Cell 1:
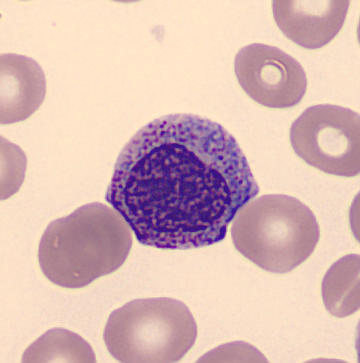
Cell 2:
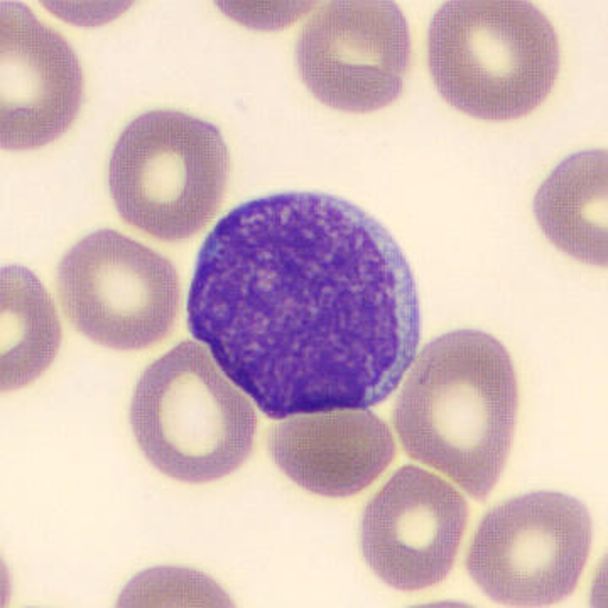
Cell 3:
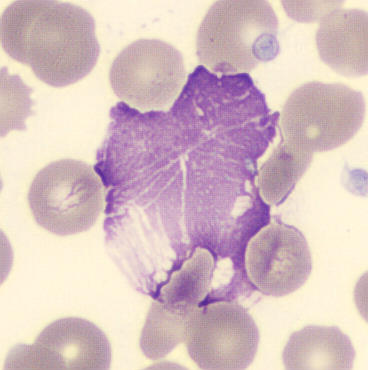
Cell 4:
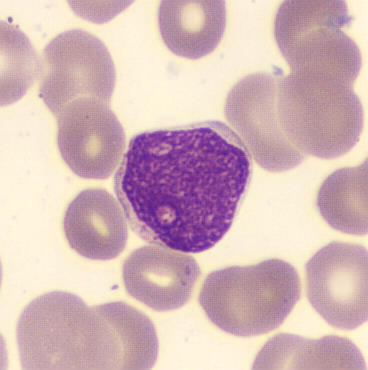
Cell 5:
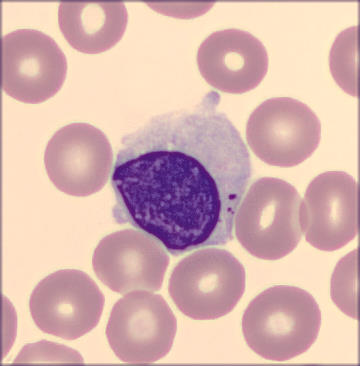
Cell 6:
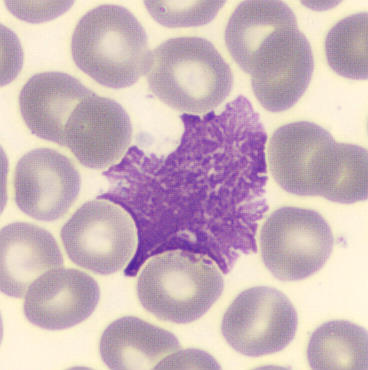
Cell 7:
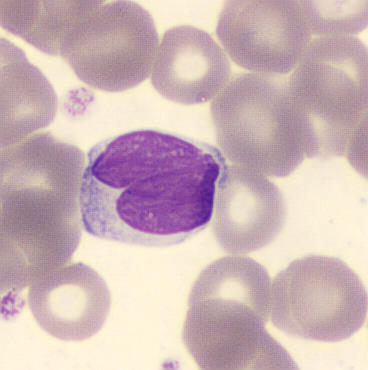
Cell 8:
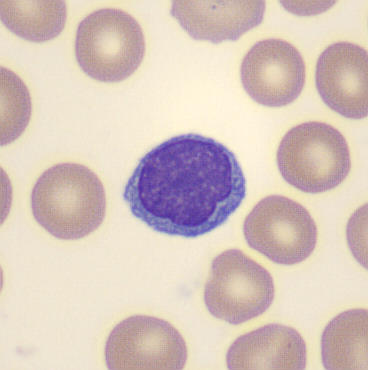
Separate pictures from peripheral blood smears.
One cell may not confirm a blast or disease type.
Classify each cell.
Cell 1: myelocyte
Cell 2: undifferentiated blast
Cell 3: lysed cell
Cell 4: myeloblast or undifferentiated blast (labeled differently on repeated readings)
Cell 5: large granular lymphocyte
Cell 6: lysed cell
Cell 7: Sézary cell
Cell 8: chronic lymphocytic leukemia cell